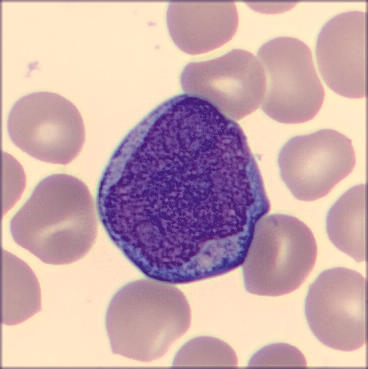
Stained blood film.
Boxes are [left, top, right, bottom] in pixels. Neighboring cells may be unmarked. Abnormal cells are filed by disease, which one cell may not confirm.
Myeloblast: [92, 92, 269, 285]